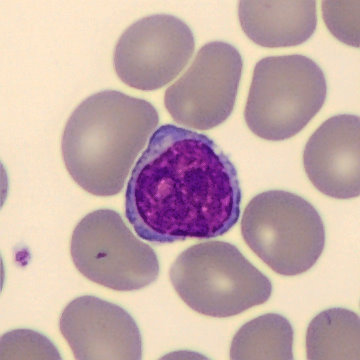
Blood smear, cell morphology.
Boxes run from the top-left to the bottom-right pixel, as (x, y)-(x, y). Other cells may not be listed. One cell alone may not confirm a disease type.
Lymphocyte: (123, 122)-(243, 245)